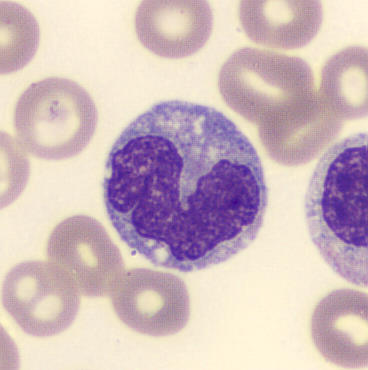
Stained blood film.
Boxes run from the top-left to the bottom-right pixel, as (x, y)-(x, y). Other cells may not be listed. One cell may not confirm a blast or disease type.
Monocyte: (96, 97)-(272, 275)